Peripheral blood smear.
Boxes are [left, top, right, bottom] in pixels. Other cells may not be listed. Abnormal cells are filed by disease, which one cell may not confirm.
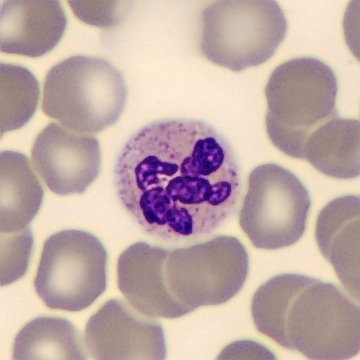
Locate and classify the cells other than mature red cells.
Neutrophil: [112, 114, 243, 243]